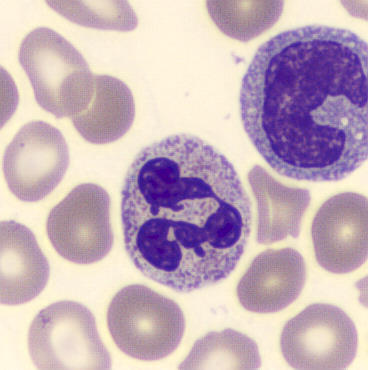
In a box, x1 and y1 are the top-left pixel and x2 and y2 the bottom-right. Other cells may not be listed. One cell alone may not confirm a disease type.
Stained blood film.
x1=116 y1=133 x2=256 y2=295: neutrophil